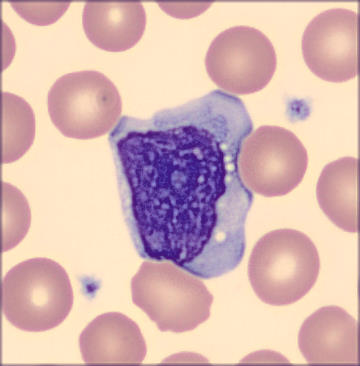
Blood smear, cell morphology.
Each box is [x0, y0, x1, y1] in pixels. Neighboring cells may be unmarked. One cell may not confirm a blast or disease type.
Marginal zone lymphoma cell: [109, 91, 256, 280]